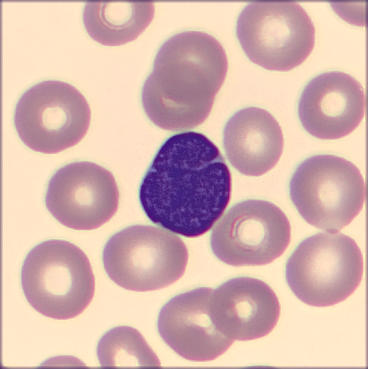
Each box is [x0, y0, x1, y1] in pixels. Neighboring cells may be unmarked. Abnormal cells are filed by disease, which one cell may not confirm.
Peripheral blood smear.
[136, 129, 231, 237]: follicular lymphoma cell